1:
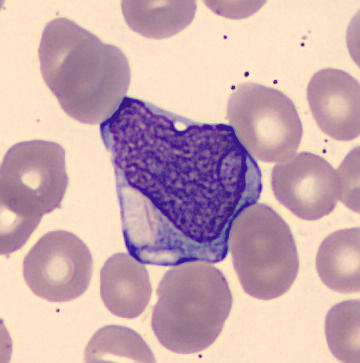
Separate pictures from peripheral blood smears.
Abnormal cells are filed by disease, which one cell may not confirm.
Myeloblast.
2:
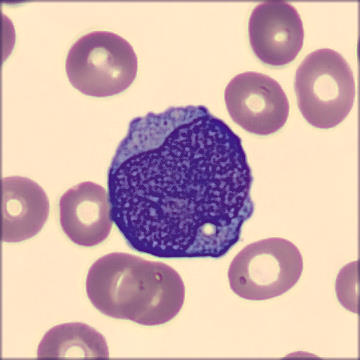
Acute promyelocytic leukemia (AML-M3) cell.
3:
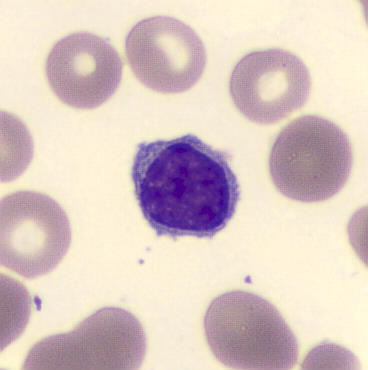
Lymphocyte.
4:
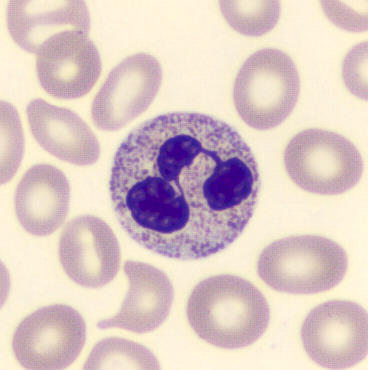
Neutrophil.
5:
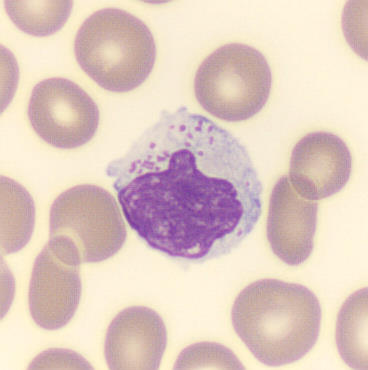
Large granular lymphocyte.
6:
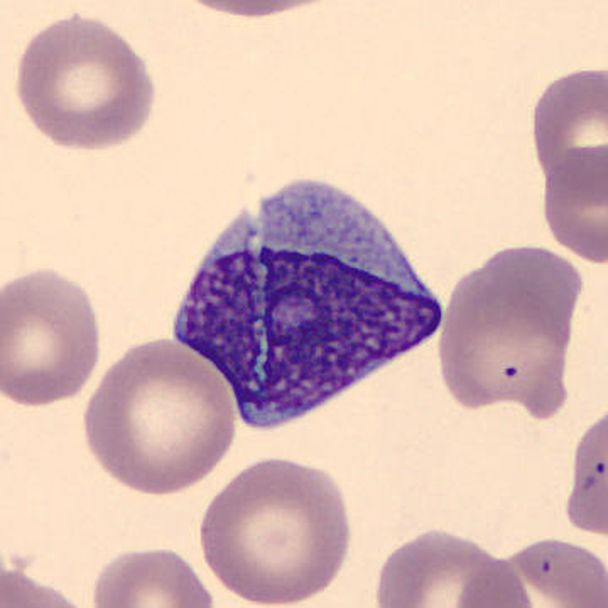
Myeloblast.